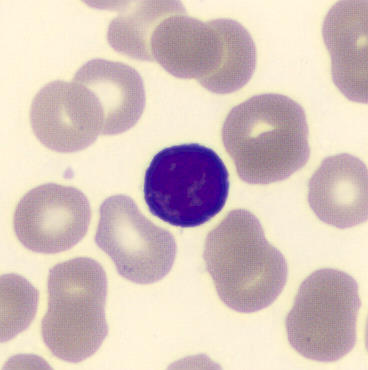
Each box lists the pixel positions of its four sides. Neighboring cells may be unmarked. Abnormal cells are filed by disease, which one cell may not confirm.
Stained blood film.
left=140, top=139, right=231, bottom=228: chronic lymphocytic leukemia cell